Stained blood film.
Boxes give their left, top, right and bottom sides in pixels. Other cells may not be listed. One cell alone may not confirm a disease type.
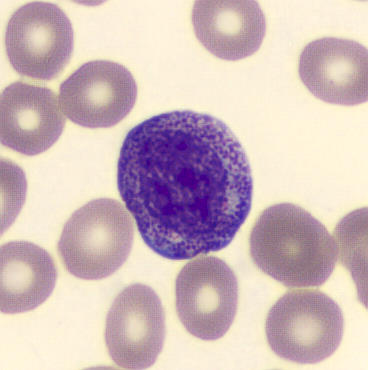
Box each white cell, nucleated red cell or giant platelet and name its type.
Promyelocyte: left=114, top=106, right=256, bottom=260